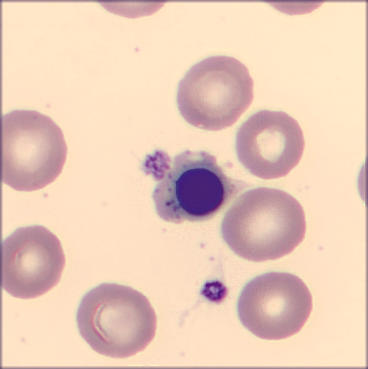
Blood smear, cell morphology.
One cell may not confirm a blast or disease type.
This is an erythroblast.